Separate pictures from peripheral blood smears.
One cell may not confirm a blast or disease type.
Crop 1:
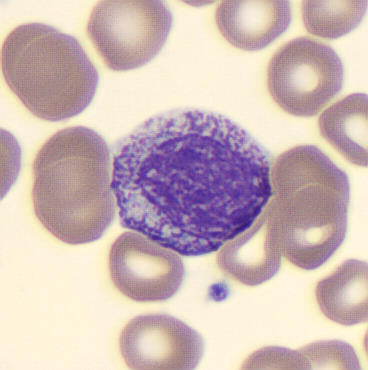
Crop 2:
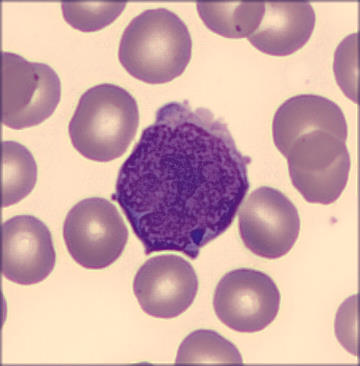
Crop 1: myelocyte
Crop 2: acute promyelocytic leukemia (AML-M3) cell